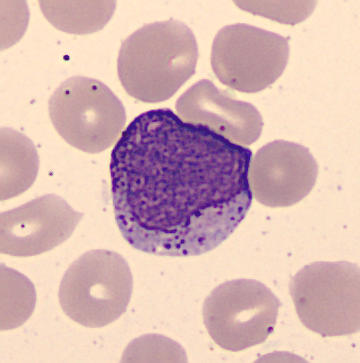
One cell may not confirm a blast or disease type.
Microscope photo of a blood film.
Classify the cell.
Myelocyte.